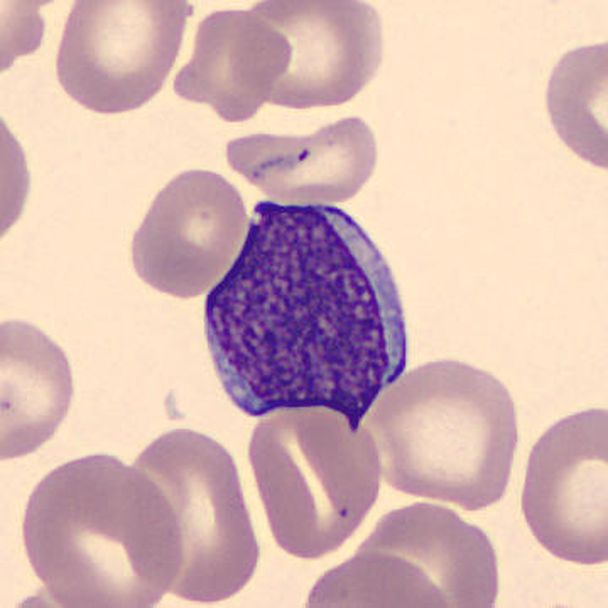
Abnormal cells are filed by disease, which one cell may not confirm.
Blood smear, cell morphology.
The cell is a myeloblast.